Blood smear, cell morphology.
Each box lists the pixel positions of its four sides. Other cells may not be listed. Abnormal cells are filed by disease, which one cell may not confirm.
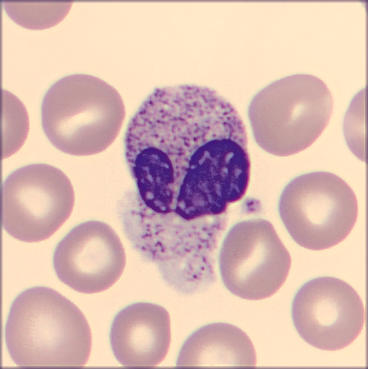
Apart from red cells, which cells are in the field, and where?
Neutrophil: left=118, top=80, right=253, bottom=297